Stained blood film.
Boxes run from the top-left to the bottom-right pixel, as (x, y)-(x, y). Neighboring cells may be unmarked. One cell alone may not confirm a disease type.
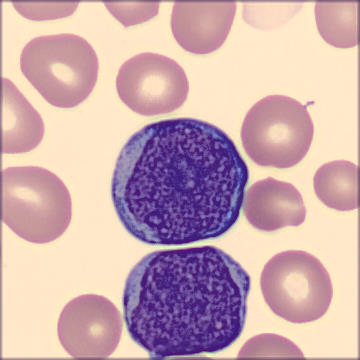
(109, 116)-(249, 249): undifferentiated blast
(122, 242)-(251, 356): undifferentiated blast